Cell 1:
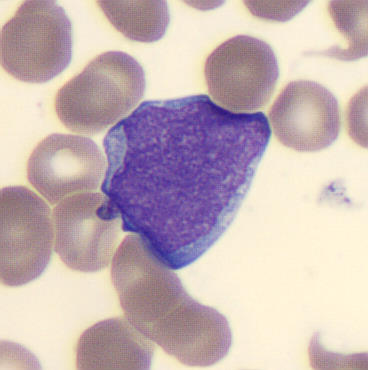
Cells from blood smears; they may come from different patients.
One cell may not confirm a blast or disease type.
Undifferentiated blast.
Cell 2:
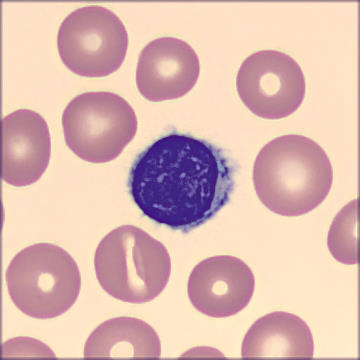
Chronic lymphocytic leukemia cell.
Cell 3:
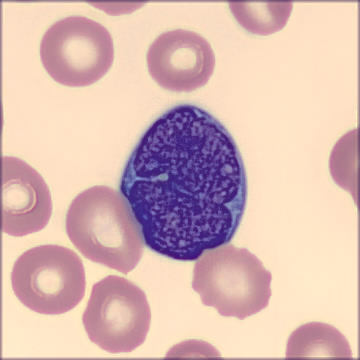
Undifferentiated blast.